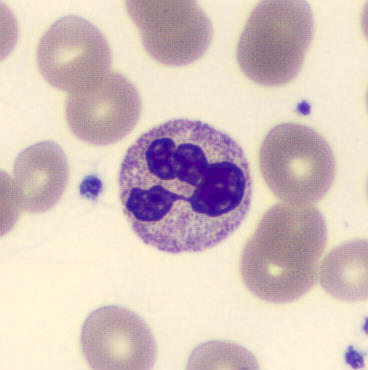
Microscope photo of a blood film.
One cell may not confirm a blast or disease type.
This is a neutrophil.